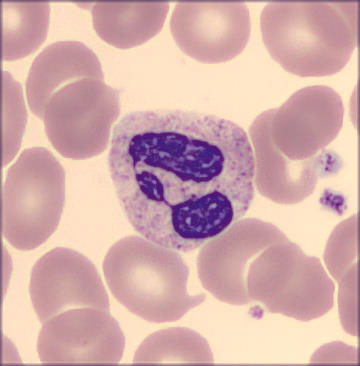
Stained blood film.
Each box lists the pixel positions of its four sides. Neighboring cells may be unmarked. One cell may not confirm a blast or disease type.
Neutrophil: left=107, top=104, right=255, bottom=253